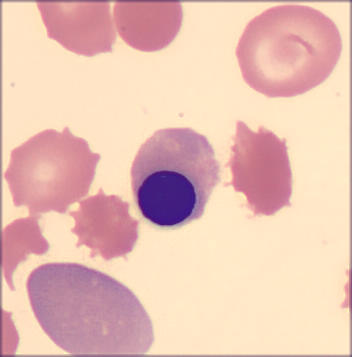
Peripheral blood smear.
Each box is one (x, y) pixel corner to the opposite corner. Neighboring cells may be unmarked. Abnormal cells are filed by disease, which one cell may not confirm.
Erythroblast: (129, 127) to (219, 228)